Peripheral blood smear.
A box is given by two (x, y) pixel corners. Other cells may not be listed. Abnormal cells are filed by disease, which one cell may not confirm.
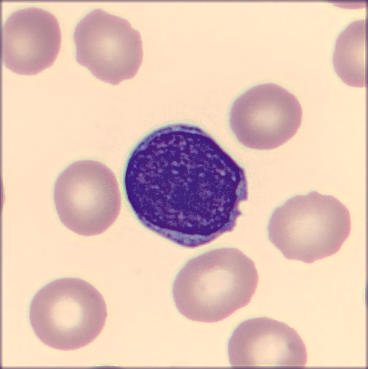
Lymphoblast: (121, 121)-(248, 249)